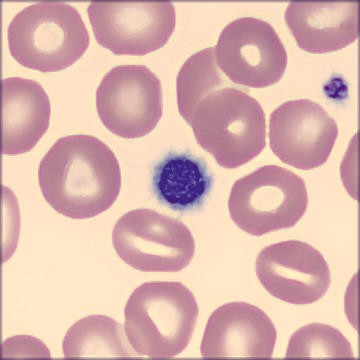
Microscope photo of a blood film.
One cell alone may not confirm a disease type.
The cell is a giant platelet.